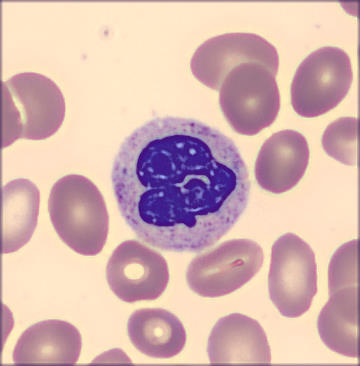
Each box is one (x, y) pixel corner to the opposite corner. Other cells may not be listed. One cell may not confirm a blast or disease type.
Stained blood film.
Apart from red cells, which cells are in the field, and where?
Neutrophil: (109, 114) to (251, 256)